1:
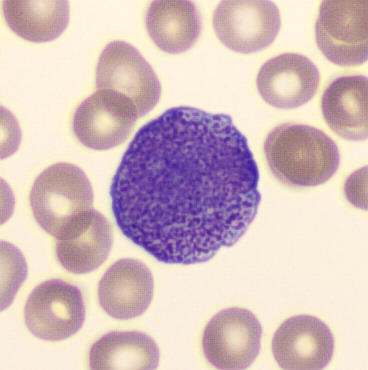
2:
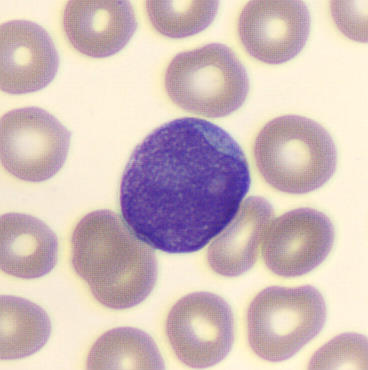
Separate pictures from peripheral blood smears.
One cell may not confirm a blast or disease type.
1: acute promyelocytic leukemia (AML-M3) cell
2: myeloblast